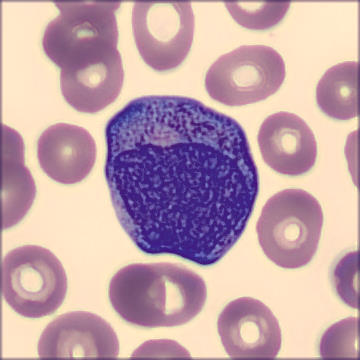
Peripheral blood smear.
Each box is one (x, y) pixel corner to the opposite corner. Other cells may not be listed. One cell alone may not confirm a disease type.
Acute promyelocytic leukemia (AML-M3) cell: (100, 94) to (261, 268)